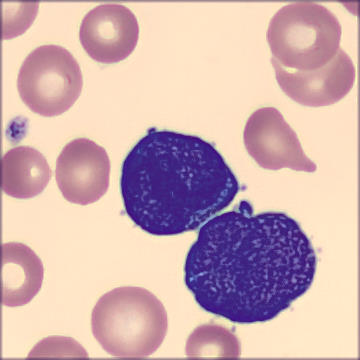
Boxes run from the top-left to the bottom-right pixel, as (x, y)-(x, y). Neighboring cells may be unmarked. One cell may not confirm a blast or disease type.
Blood smear, cell morphology.
Acute promyelocytic leukemia (AML-M3) cell: (117, 125)-(239, 236)
Acute promyelocytic leukemia (AML-M3) cell: (181, 199)-(319, 324)